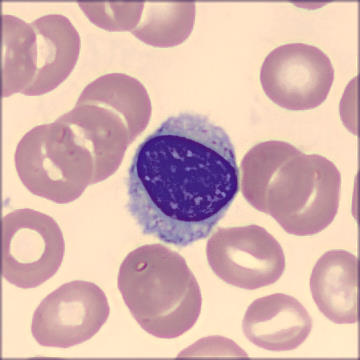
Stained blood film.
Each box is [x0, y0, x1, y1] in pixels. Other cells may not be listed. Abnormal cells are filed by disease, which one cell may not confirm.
Large granular lymphocyte: [126, 111, 239, 247]